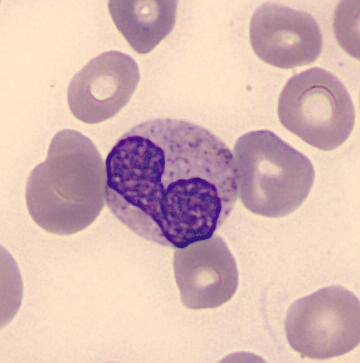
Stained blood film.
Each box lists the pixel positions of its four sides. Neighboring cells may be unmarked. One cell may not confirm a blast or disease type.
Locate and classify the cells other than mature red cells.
Metamyelocyte: left=102, top=114, right=239, bottom=252